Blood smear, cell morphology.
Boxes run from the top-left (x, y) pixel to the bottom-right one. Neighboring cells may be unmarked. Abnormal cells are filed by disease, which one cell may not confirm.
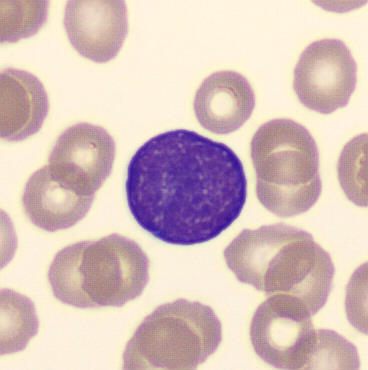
Mantle cell lymphoma cell: (123, 125) to (250, 250)